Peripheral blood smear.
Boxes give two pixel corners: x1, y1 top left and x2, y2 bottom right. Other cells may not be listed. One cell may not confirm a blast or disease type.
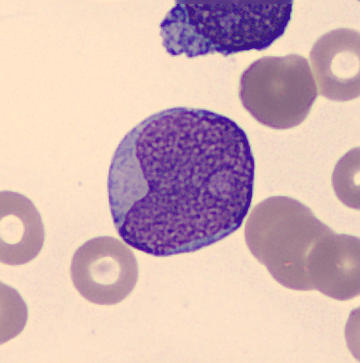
Myeloblast: x1=105 y1=103 x2=258 y2=256